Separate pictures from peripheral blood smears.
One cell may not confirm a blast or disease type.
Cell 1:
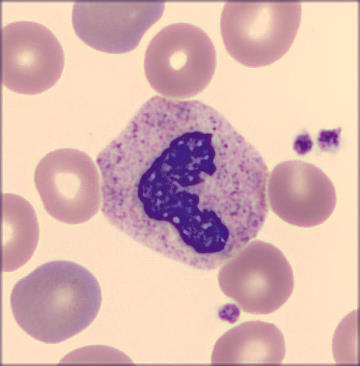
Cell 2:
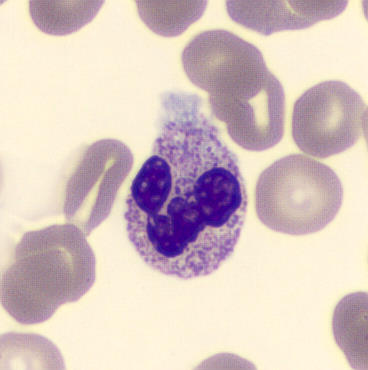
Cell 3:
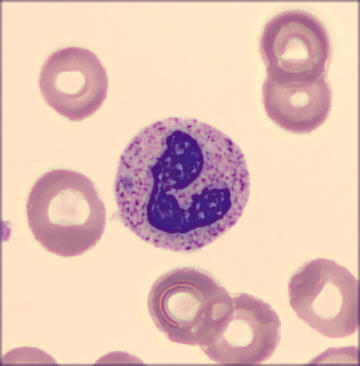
Cell 1: neutrophil
Cell 2: neutrophil
Cell 3: neutrophil